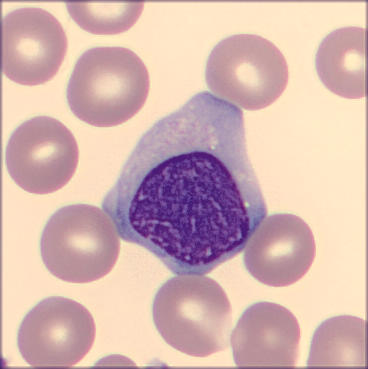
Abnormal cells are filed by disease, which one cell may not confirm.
Peripheral blood smear.
Hyperbasophilic/activated lymphocyte.